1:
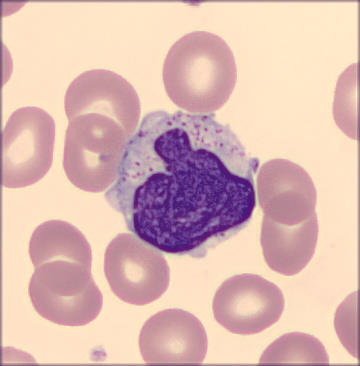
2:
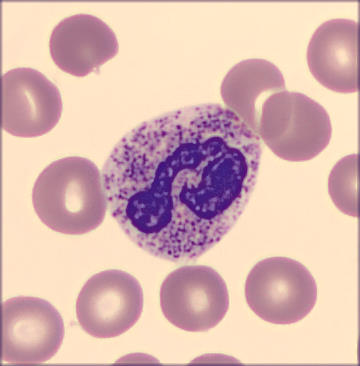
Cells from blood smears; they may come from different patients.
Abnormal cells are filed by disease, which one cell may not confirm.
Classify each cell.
1: large granular lymphocyte
2: neutrophil